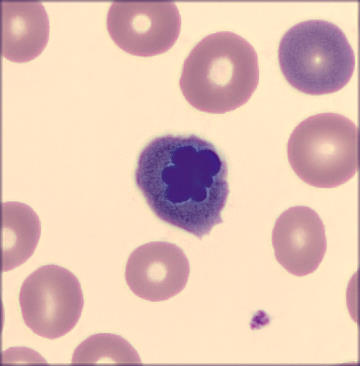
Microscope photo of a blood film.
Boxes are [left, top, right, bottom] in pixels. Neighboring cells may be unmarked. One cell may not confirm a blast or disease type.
[134, 132, 229, 237]: erythroblast